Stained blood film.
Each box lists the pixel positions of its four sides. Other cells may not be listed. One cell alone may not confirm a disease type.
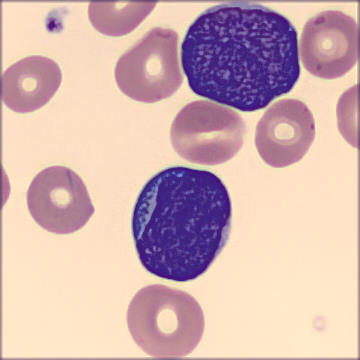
Lymphoblast: left=130, top=164, right=234, bottom=282
Lymphoblast: left=180, top=2, right=299, bottom=112